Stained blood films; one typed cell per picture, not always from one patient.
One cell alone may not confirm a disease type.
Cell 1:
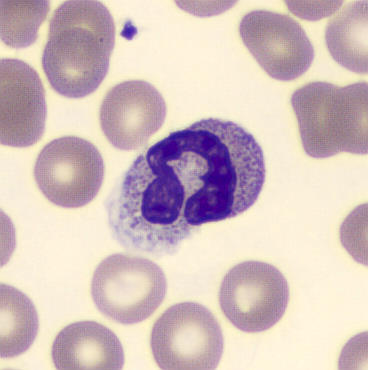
Neutrophil.
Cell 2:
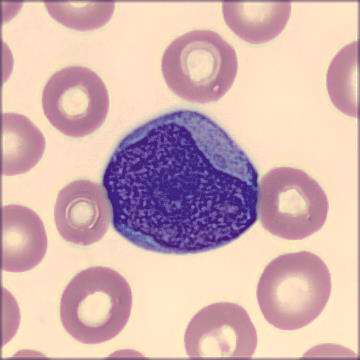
Myeloblast.